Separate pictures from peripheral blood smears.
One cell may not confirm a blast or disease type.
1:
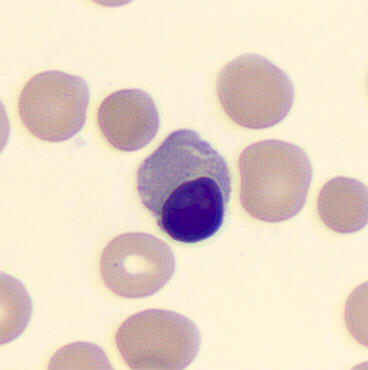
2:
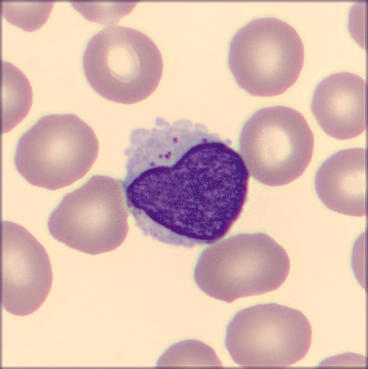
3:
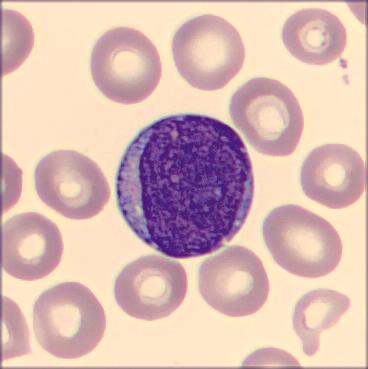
1: erythroblast
2: large granular lymphocyte
3: myeloblast